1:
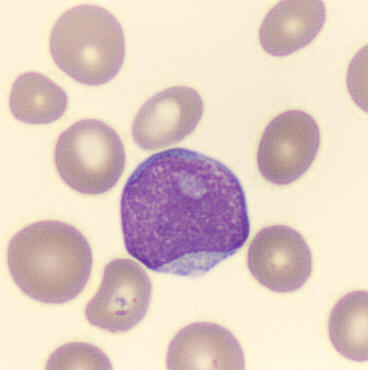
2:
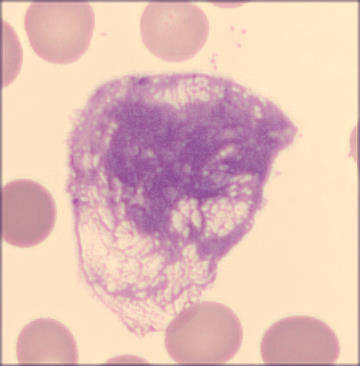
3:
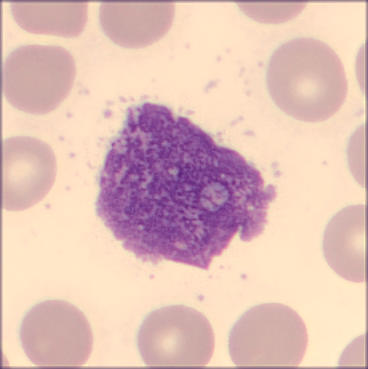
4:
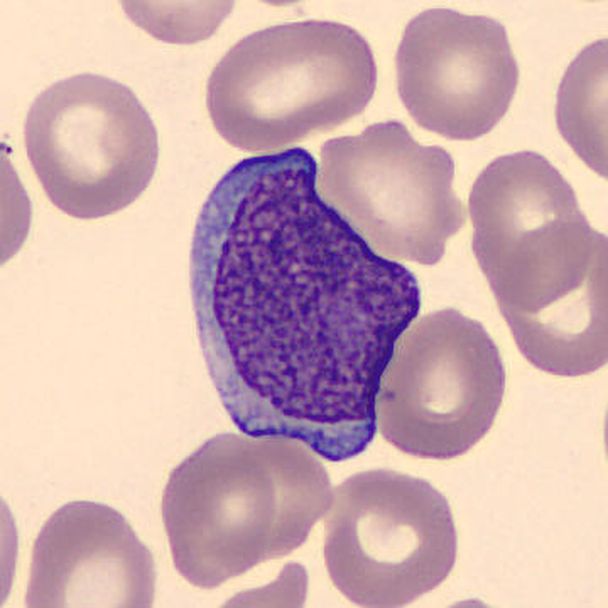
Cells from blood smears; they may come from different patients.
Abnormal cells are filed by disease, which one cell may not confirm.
1: undifferentiated blast
2: lysed cell
3: lysed cell
4: myeloblast